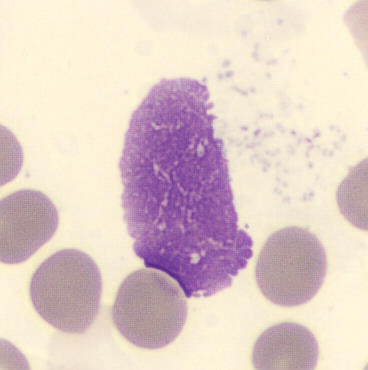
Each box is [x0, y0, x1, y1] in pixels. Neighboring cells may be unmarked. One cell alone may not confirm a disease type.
Stained blood film.
Lysed cell: [115, 73, 249, 304]